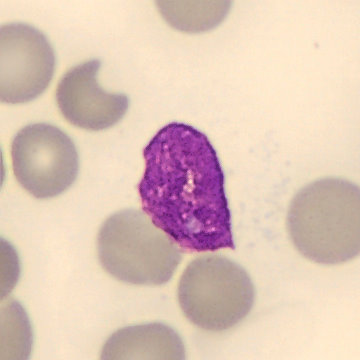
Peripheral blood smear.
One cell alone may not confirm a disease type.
This is a lysed cell.